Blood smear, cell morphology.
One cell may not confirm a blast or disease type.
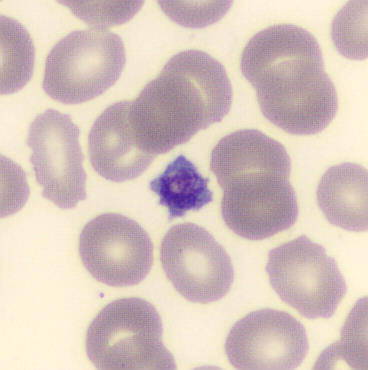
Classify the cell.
Giant platelet.